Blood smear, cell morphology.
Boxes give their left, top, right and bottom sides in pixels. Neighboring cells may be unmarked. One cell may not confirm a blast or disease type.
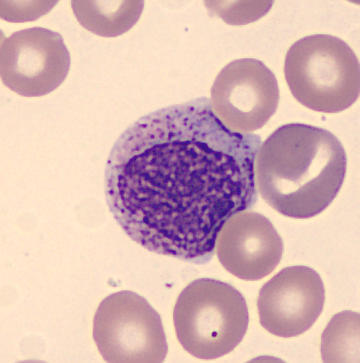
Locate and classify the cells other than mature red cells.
Myelocyte: left=102, top=99, right=260, bottom=264